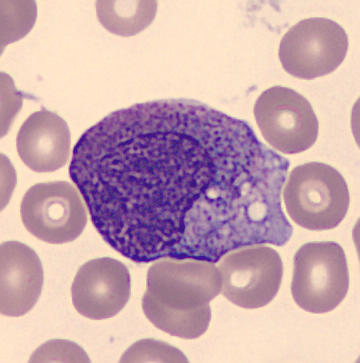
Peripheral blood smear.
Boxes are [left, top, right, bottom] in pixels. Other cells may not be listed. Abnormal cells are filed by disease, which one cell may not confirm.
[72, 96, 288, 269]: promyelocyte